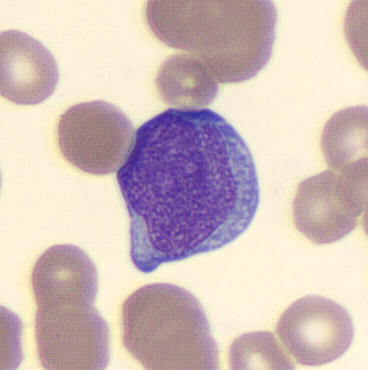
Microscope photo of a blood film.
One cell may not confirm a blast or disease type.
Undifferentiated blast.